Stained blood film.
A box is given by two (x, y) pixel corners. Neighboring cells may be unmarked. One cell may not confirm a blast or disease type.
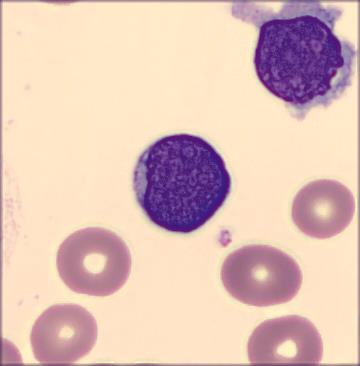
Lymphoblast: (131, 131)-(231, 234)